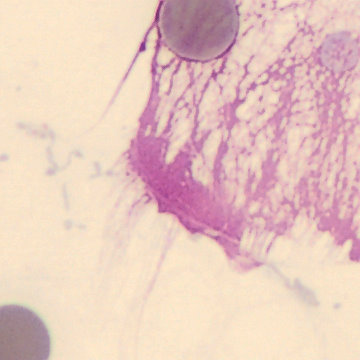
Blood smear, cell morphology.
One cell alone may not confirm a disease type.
Classified as a lysed cell.